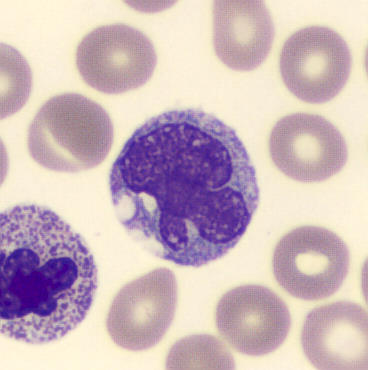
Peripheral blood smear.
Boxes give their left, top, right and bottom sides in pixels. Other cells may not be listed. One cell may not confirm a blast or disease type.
left=106, top=105, right=262, bottom=269: monocyte